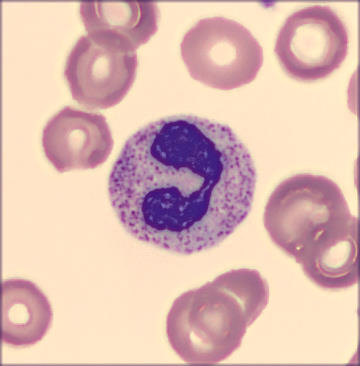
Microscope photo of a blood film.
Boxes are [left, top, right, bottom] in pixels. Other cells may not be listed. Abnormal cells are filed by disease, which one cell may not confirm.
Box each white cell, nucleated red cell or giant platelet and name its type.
Neutrophil: [106, 113, 257, 258]